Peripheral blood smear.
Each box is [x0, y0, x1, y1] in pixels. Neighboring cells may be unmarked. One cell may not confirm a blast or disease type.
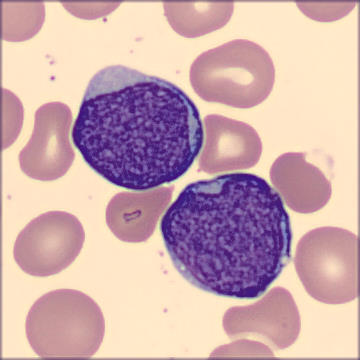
[70, 62, 203, 192]: undifferentiated blast
[159, 170, 293, 300]: undifferentiated blast